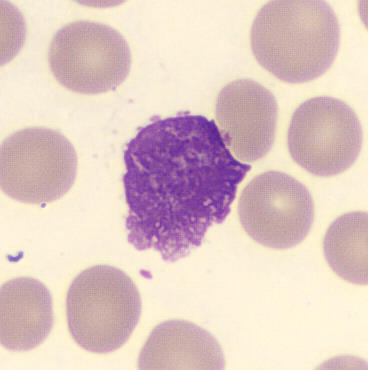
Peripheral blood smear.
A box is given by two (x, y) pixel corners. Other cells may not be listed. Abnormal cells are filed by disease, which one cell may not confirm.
(117, 109)-(248, 263): lysed cell